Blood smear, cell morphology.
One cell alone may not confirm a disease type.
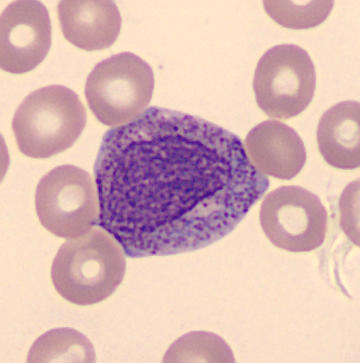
Promyelocyte.